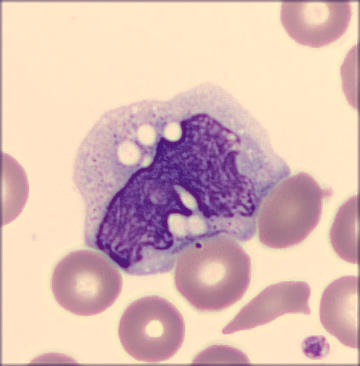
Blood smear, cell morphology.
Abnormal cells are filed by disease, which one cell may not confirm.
Classified as a monocyte.